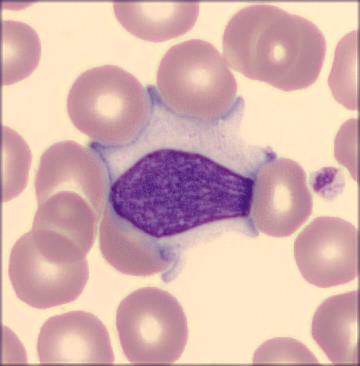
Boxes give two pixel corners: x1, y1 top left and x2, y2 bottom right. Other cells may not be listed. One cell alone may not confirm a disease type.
Peripheral blood smear.
x1=100 y1=93 x2=263 y2=279: hyperbasophilic/activated lymphocyte